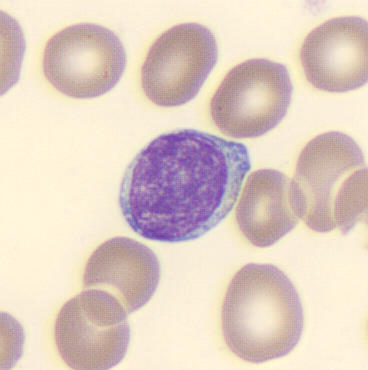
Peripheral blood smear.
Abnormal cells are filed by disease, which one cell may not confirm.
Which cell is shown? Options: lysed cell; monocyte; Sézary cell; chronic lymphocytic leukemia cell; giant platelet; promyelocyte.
Chronic lymphocytic leukemia cell.